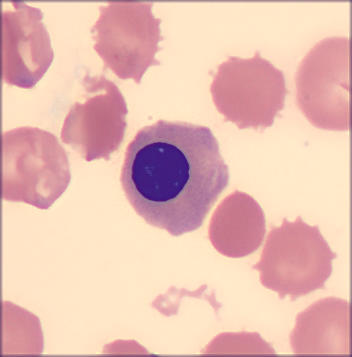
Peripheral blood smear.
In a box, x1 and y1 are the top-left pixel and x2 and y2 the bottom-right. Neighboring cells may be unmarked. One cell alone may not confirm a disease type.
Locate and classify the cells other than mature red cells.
Erythroblast: x1=122 y1=118 x2=228 y2=235